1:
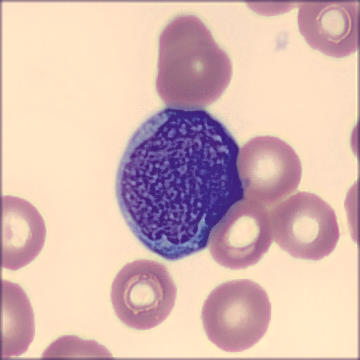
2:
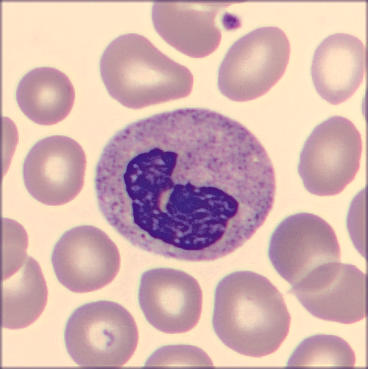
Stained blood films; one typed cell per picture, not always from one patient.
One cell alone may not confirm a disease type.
1: undifferentiated blast
2: neutrophil